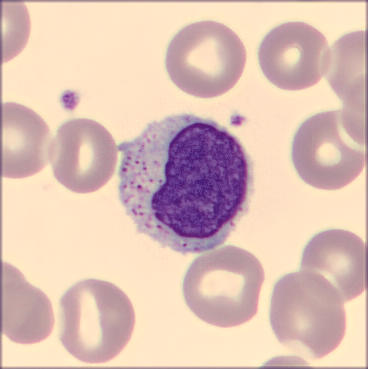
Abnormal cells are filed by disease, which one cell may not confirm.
Peripheral blood smear.
The cell is a large granular lymphocyte.